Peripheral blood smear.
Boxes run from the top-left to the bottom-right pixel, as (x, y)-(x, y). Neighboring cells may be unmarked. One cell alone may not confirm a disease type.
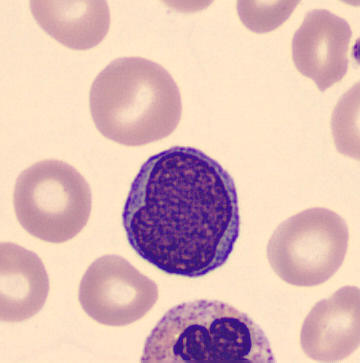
(121, 143)-(240, 278): marginal zone lymphoma cell
(121, 300)-(282, 357): neutrophil